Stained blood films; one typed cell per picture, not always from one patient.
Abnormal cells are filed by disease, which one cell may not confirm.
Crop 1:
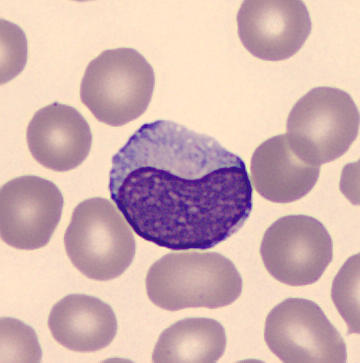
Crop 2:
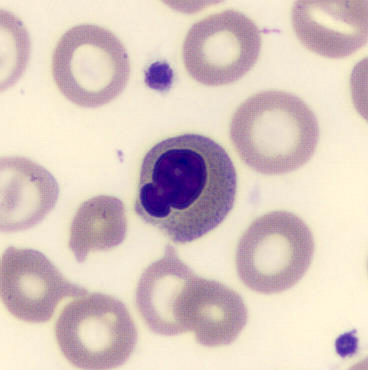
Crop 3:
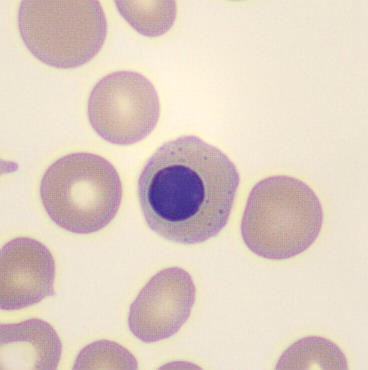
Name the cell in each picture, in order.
Crop 1: hyperbasophilic/activated lymphocyte
Crop 2: erythroblast
Crop 3: erythroblast